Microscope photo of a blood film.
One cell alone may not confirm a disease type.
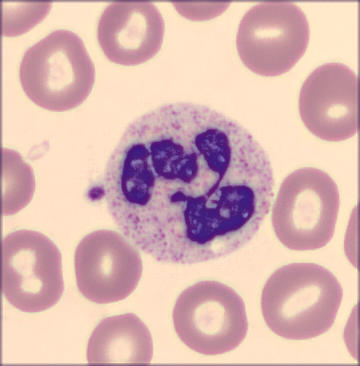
Neutrophil.